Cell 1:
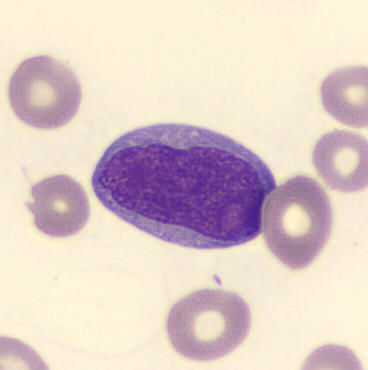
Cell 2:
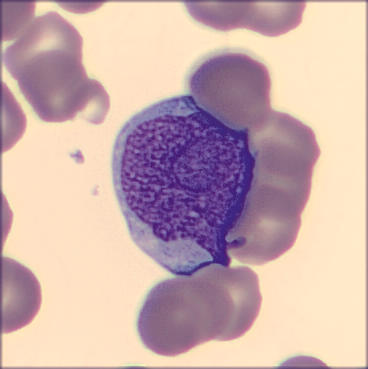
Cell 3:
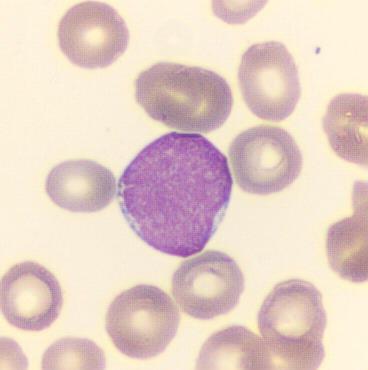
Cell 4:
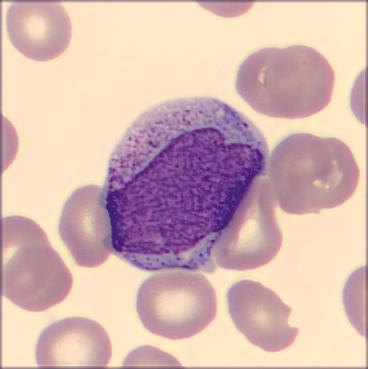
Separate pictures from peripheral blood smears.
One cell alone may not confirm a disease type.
Cell 1: myeloblast
Cell 2: lymphoblast
Cell 3: lymphoblast
Cell 4: myeloblast